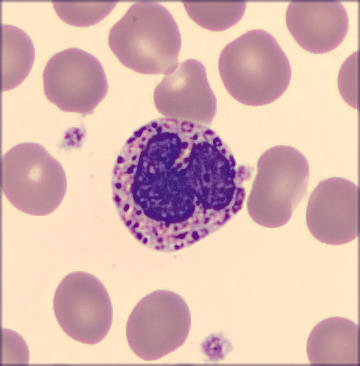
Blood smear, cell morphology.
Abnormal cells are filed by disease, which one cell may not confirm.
Classified as a basophil.